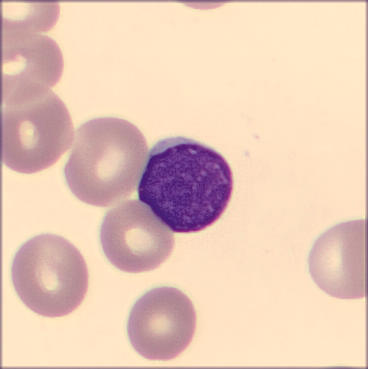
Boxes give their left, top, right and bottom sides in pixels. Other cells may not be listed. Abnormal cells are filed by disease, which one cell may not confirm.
Microscope photo of a blood film.
Lymphoblast: left=136, top=136, right=234, bottom=234